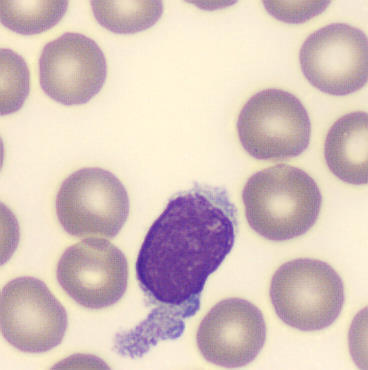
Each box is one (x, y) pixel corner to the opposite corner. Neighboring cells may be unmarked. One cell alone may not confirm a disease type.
Peripheral blood smear.
Large granular lymphocyte: (133, 179) to (240, 322)